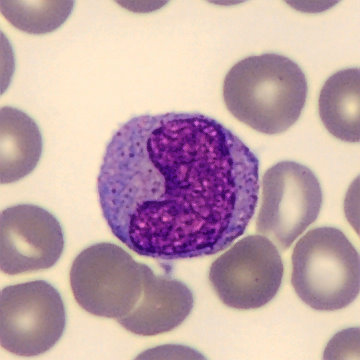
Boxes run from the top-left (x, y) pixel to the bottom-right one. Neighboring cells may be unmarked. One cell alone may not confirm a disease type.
Stained blood film.
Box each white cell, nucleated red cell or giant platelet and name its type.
Monocyte: (91, 106) to (262, 261)